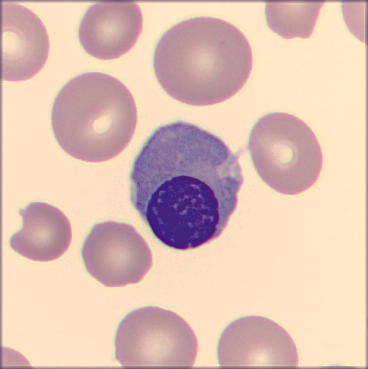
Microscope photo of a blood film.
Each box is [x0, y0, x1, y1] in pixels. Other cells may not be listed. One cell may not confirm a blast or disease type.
[128, 119, 242, 250]: erythroblast